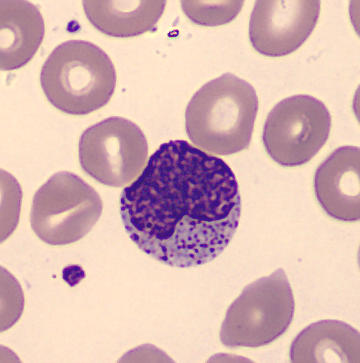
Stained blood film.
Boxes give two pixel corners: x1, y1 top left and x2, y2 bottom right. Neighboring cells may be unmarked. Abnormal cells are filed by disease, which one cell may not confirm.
x1=119 y1=138 x2=243 y2=270: metamyelocyte